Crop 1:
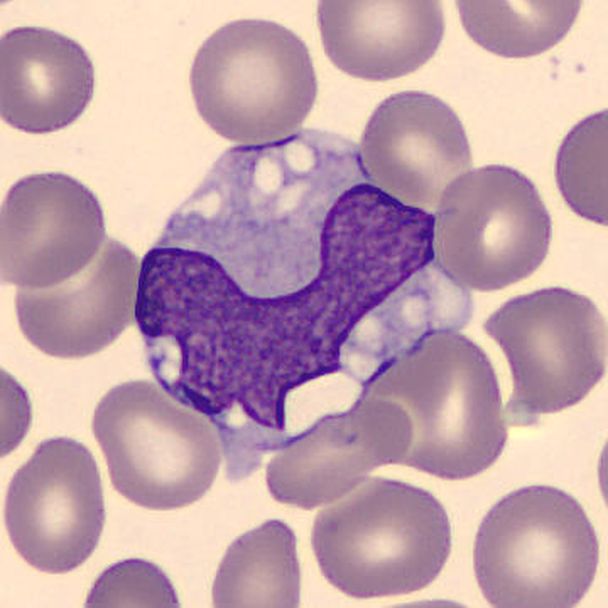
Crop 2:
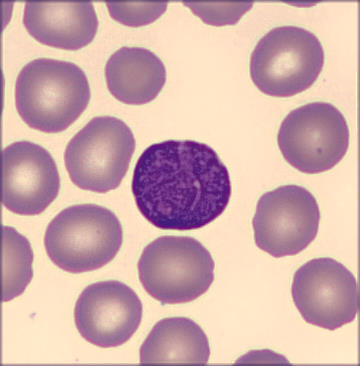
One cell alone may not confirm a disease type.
Stained blood films; one typed cell per picture, not always from one patient.
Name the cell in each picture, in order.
Crop 1: monocyte
Crop 2: follicular lymphoma cell